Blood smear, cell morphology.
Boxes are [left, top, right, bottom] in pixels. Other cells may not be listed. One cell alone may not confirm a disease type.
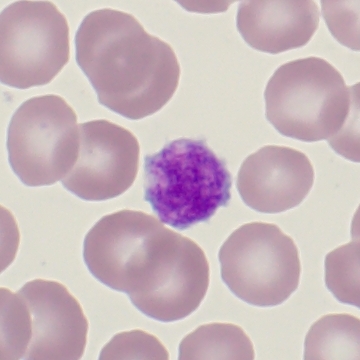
Giant platelet: [141, 132, 232, 232]